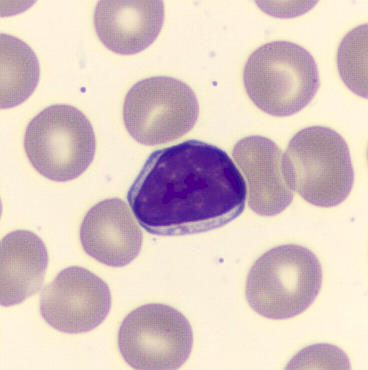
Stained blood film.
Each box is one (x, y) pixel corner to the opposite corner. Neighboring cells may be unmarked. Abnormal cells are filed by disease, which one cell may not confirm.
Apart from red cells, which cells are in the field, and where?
Chronic lymphocytic leukemia cell: (127, 137) to (246, 239)